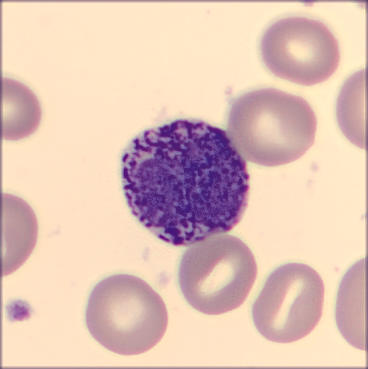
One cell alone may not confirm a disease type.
Blood smear, cell morphology.
Basophil.